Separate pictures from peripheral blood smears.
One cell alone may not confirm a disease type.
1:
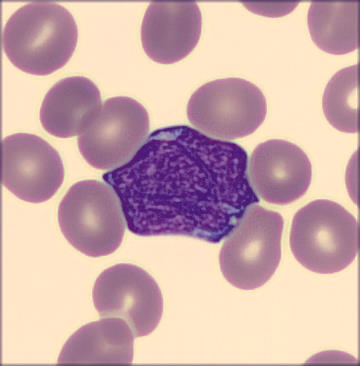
Follicular lymphoma cell.
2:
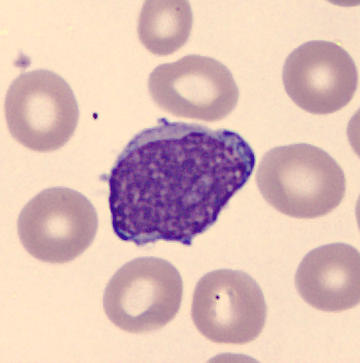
Lymphoblast.
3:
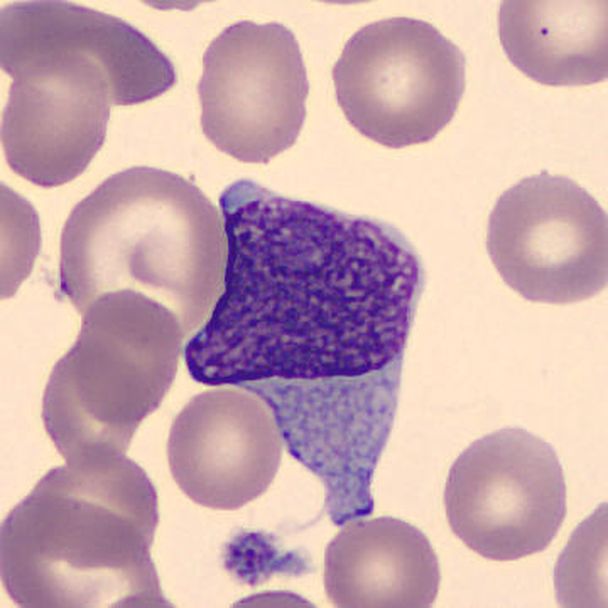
Myeloblast.